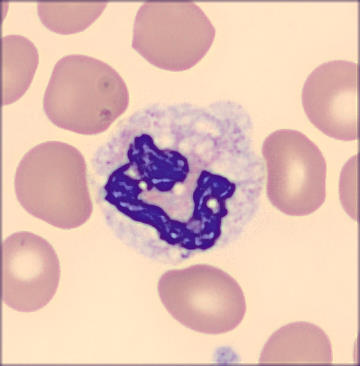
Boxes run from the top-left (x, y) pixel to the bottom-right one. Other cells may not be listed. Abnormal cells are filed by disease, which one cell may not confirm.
Stained blood film.
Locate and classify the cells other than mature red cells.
Neutrophil: (93, 97) to (262, 267)